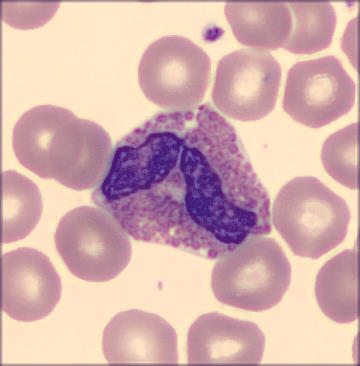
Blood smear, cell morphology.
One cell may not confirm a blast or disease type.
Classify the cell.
The cell is an eosinophil.